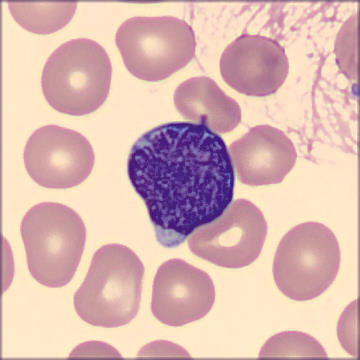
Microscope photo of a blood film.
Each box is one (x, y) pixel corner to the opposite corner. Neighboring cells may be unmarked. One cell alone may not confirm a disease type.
(125, 119) to (236, 248): undifferentiated blast